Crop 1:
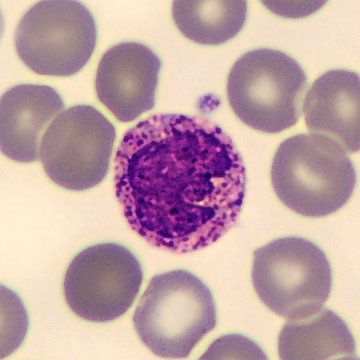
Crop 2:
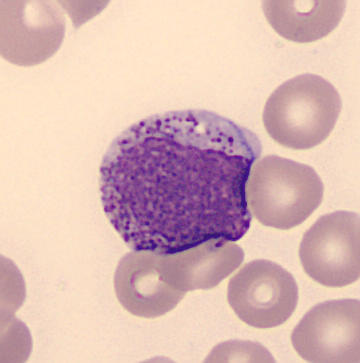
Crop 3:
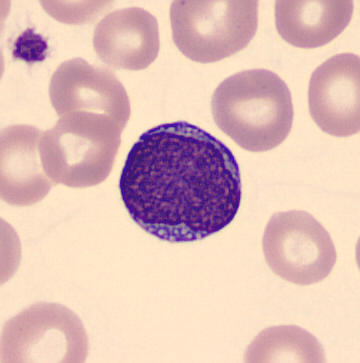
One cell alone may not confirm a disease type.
Stained blood films; one typed cell per picture, not always from one patient.
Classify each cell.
Crop 1: basophil
Crop 2: large granular lymphocyte
Crop 3: marginal zone lymphoma cell